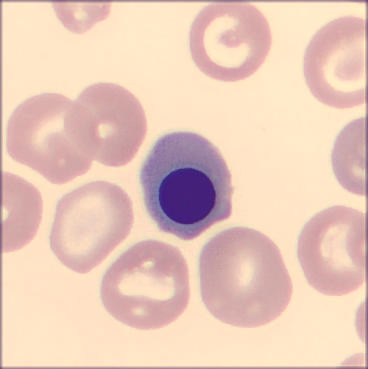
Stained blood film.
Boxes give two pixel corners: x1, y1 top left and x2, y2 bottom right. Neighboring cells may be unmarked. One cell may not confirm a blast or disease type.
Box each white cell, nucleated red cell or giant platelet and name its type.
Erythroblast: x1=140 y1=131 x2=232 y2=240